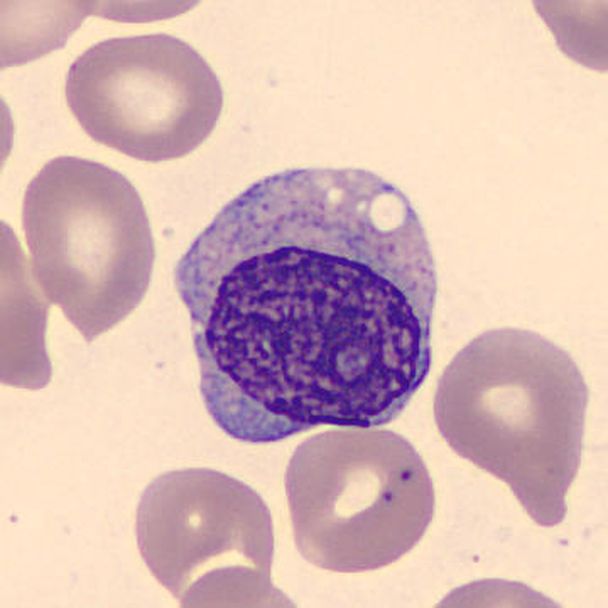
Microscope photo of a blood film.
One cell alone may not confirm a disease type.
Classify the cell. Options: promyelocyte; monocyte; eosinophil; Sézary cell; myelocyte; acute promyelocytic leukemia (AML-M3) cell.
Monocyte.